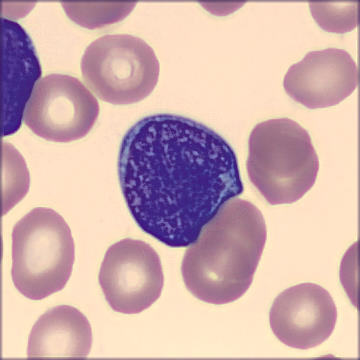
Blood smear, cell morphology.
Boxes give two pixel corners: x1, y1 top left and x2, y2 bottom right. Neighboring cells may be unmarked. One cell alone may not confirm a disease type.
x1=115 y1=110 x2=240 y2=249: undifferentiated blast